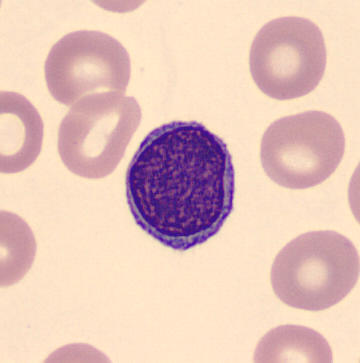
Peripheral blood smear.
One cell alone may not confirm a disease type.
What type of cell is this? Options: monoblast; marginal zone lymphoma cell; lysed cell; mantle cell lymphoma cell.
This is a marginal zone lymphoma cell.